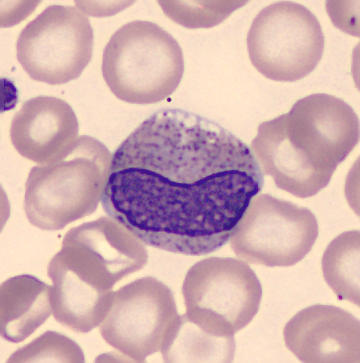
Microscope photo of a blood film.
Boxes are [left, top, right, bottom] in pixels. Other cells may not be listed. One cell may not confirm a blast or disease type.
[101, 104, 262, 255]: metamyelocyte